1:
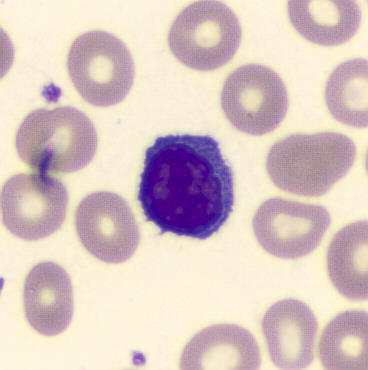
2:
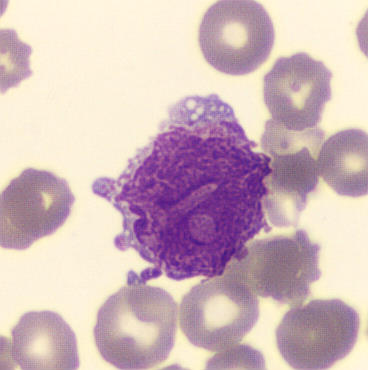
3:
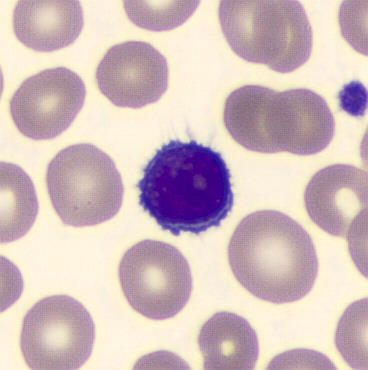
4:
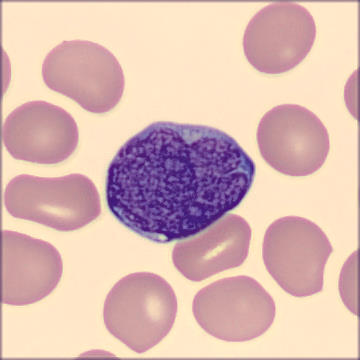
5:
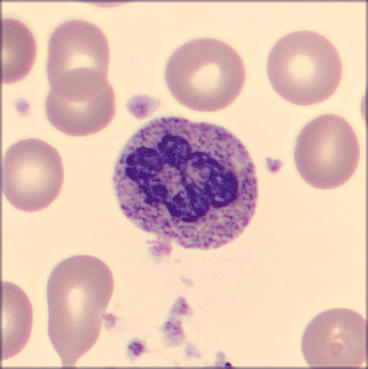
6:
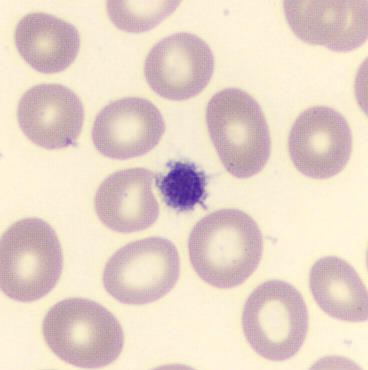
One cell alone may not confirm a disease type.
Stained blood films; one typed cell per picture, not always from one patient.
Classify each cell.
1: lymphocyte
2: acute promyelocytic leukemia (AML-M3) cell
3: lymphocyte
4: undifferentiated blast
5: neutrophil
6: giant platelet